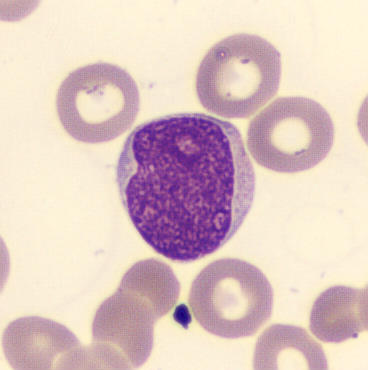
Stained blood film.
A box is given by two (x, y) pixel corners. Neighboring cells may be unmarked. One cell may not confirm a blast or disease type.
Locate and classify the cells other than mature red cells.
Myeloblast: (116, 110)-(256, 263)